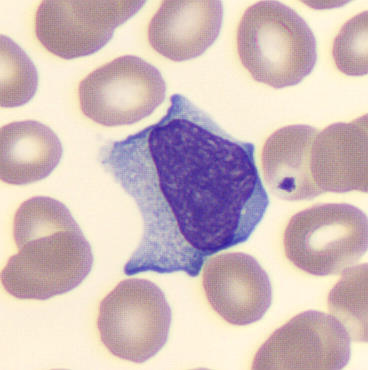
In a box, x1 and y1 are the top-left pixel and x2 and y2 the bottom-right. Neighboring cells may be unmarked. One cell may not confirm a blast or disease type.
Microscope photo of a blood film.
Hyperbasophilic/activated lymphocyte: x1=99 y1=91 x2=272 y2=279